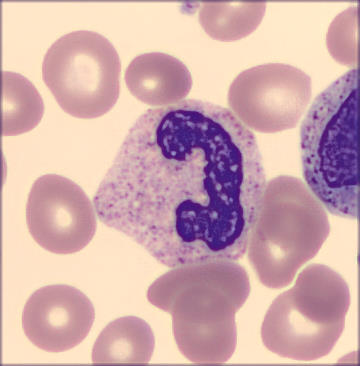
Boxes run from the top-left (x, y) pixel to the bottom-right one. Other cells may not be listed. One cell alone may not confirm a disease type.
Stained blood film.
Neutrophil: (93, 98) to (262, 270)